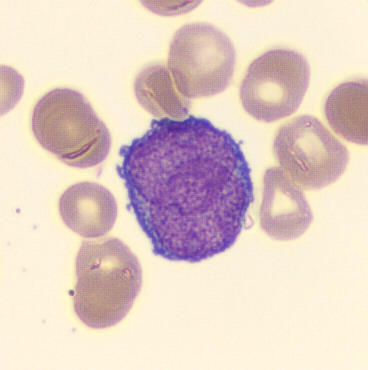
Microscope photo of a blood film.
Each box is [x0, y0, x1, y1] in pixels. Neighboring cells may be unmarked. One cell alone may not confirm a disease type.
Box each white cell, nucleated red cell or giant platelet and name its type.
Acute promyelocytic leukemia (AML-M3) cell: [115, 110, 257, 265]